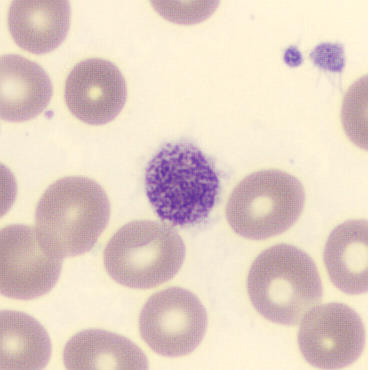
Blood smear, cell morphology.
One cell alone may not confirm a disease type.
The cell is a giant platelet.